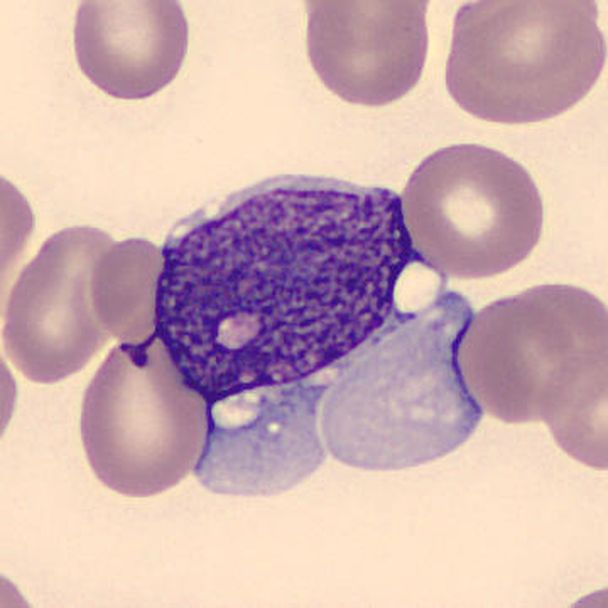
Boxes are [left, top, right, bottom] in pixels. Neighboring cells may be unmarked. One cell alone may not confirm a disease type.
Blood smear, cell morphology.
Hyperbasophilic/activated lymphocyte: [152, 171, 472, 497]